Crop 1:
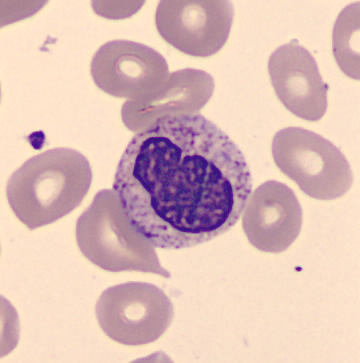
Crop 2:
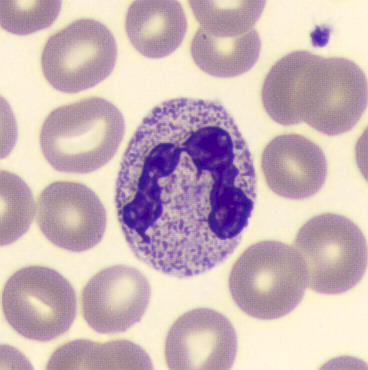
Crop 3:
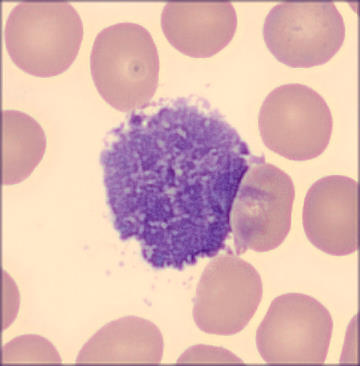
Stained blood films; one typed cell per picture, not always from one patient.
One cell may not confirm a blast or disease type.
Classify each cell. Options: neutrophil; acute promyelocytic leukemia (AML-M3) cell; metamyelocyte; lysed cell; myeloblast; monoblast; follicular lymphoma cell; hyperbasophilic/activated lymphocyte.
Crop 1: metamyelocyte
Crop 2: neutrophil
Crop 3: lysed cell